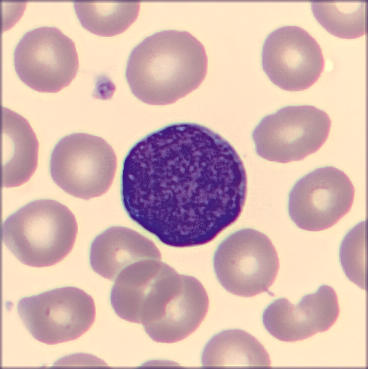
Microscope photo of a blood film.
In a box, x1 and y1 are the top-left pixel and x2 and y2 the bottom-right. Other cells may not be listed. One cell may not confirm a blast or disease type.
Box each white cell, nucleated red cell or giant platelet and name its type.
Lymphoblast: x1=120 y1=119 x2=247 y2=249